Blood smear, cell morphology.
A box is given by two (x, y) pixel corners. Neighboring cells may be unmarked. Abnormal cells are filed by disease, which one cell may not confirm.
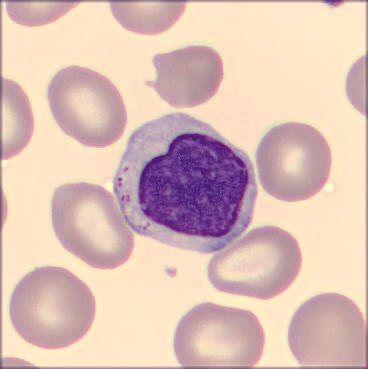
(112, 109)-(256, 255): large granular lymphocyte